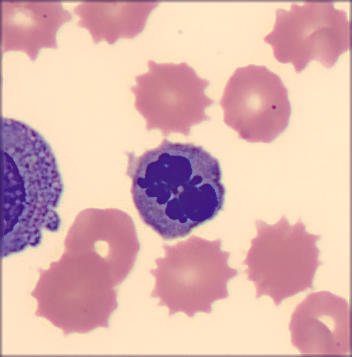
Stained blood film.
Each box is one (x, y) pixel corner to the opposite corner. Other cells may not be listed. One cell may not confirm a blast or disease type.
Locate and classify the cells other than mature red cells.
Erythroblast: (129, 137) to (226, 241)